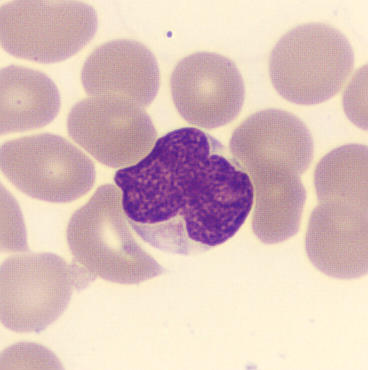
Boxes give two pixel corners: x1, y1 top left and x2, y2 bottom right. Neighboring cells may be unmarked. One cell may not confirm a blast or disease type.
Peripheral blood smear.
x1=113 y1=125 x2=255 y2=259: myeloblast